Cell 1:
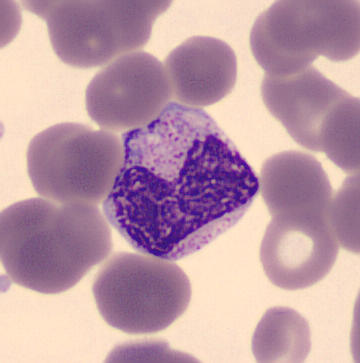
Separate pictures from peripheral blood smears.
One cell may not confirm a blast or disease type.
Metamyelocyte.
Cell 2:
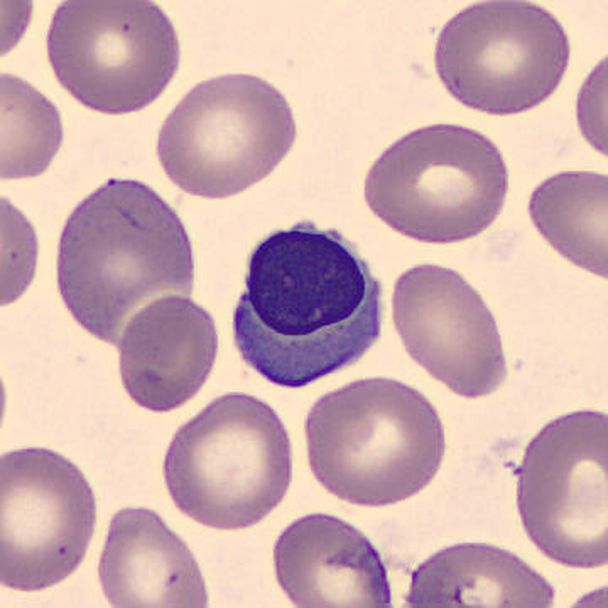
Erythroblast.
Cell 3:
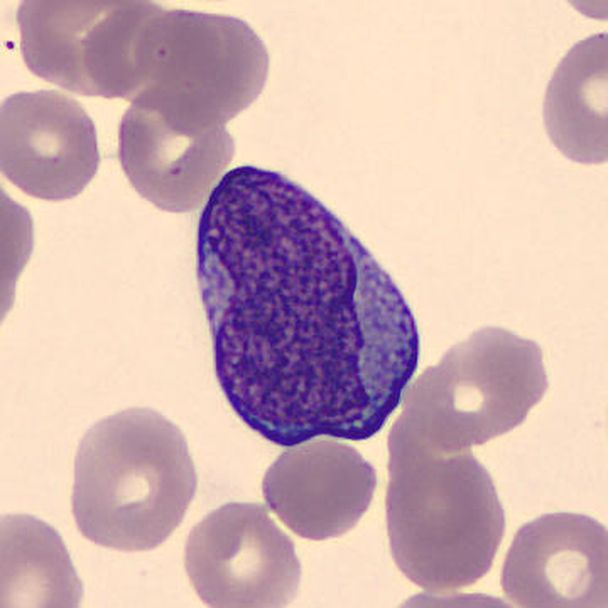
Myeloblast.
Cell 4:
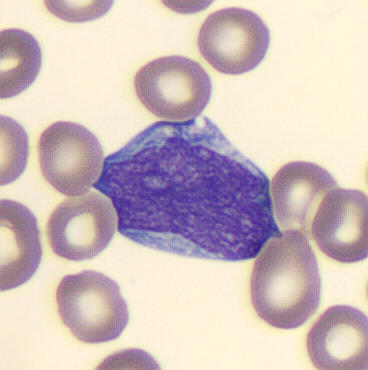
Myeloblast.